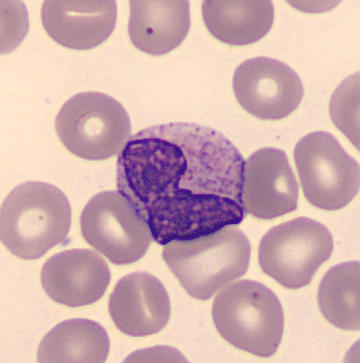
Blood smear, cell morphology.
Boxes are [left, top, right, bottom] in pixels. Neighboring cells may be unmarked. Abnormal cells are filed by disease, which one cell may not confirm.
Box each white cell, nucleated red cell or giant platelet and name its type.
Metamyelocyte: [113, 119, 248, 247]